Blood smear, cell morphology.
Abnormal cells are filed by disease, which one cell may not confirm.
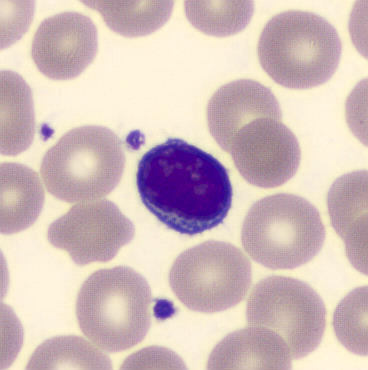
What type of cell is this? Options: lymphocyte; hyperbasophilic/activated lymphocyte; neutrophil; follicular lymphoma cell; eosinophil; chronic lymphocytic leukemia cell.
Lymphocyte.